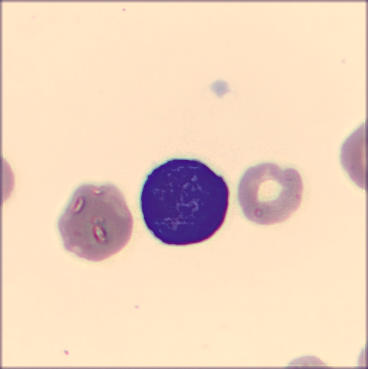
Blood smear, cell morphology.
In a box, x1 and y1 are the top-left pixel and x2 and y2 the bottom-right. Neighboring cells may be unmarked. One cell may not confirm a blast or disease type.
x1=138 y1=154 x2=230 y2=247: lymphoblast